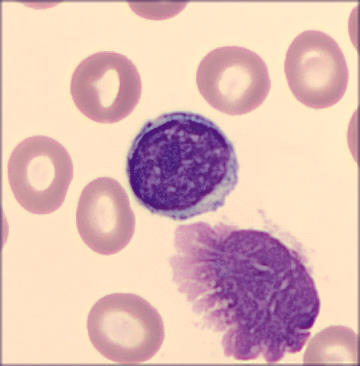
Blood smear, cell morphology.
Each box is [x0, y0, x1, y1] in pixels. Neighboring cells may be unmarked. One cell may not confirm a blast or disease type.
[124, 108, 239, 221]: chronic lymphocytic leukemia cell
[166, 232, 318, 366]: lysed cell